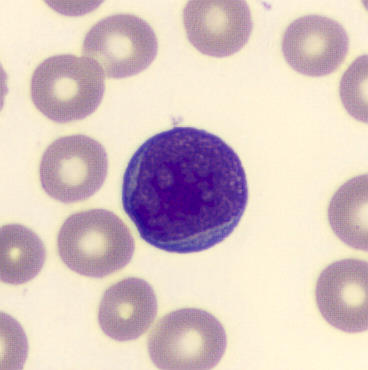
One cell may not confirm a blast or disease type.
Blood smear, cell morphology.
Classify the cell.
This is a myeloblast.